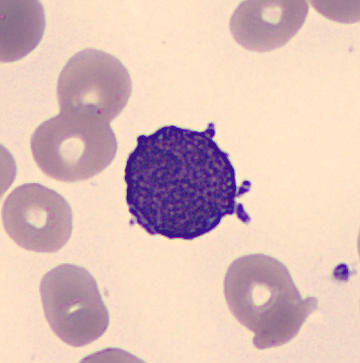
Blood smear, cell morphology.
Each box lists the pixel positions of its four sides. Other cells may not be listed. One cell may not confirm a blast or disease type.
Acute promyelocytic leukemia (AML-M3) cell: left=123, top=122, right=237, bottom=242